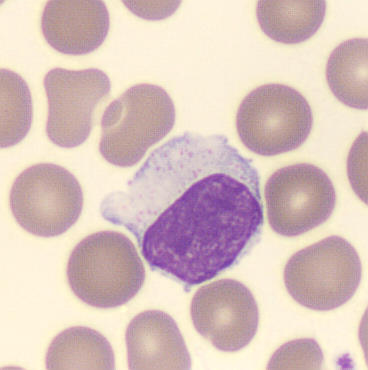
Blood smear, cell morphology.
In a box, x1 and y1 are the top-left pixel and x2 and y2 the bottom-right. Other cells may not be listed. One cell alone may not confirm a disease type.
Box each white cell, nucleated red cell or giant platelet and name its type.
Large granular lymphocyte: x1=110 y1=130 x2=267 y2=288